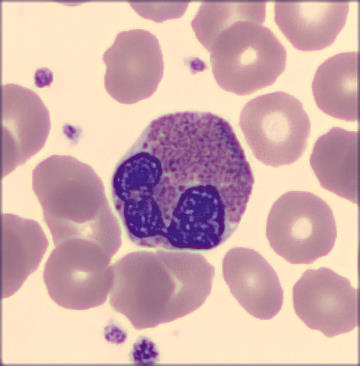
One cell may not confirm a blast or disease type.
Blood smear, cell morphology.
The cell is an eosinophil.